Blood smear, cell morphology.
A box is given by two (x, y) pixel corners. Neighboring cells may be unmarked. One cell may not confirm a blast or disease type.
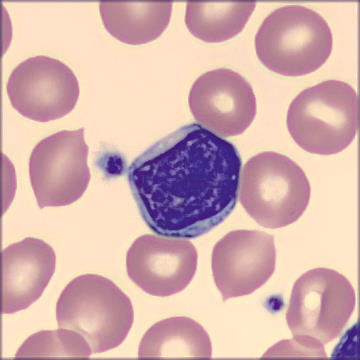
Chronic lymphocytic leukemia cell: (126, 120)-(243, 239)
Chronic lymphocytic leukemia cell: (327, 311)-(360, 360)